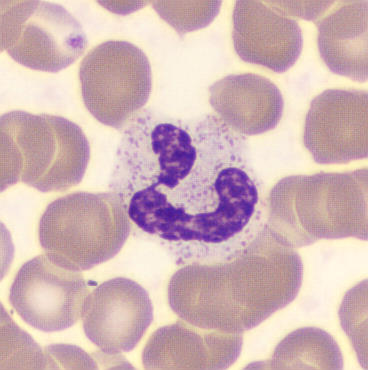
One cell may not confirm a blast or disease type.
Peripheral blood smear.
Classified as a neutrophil.